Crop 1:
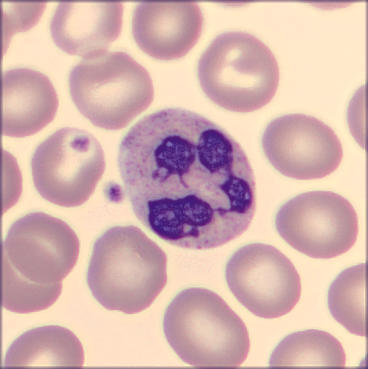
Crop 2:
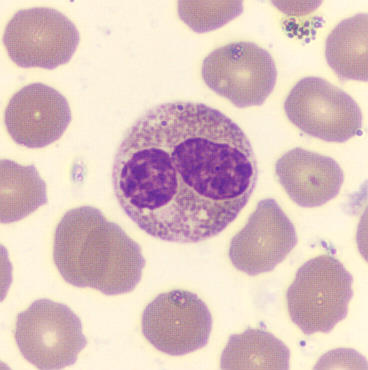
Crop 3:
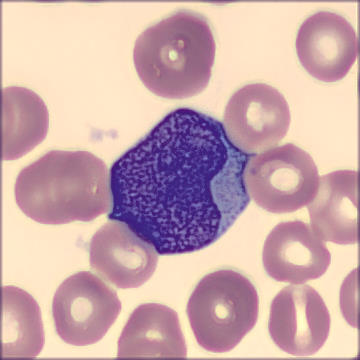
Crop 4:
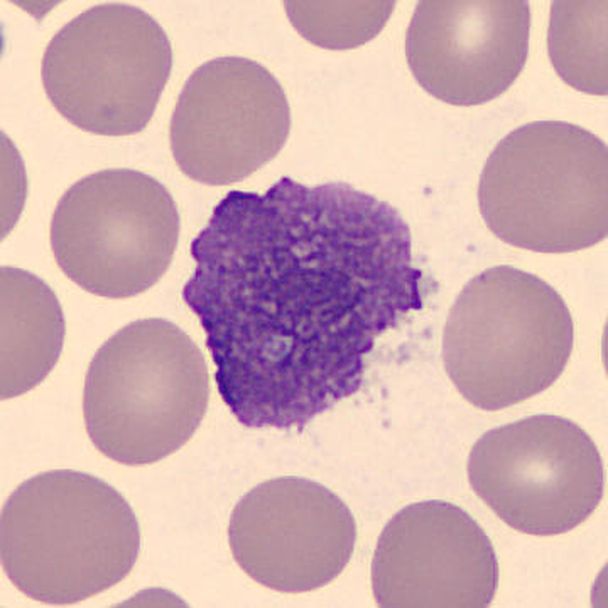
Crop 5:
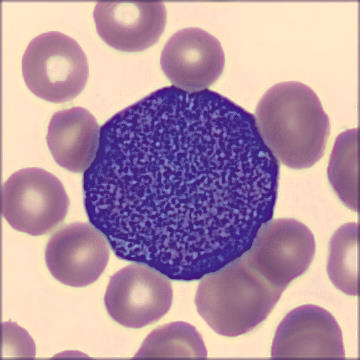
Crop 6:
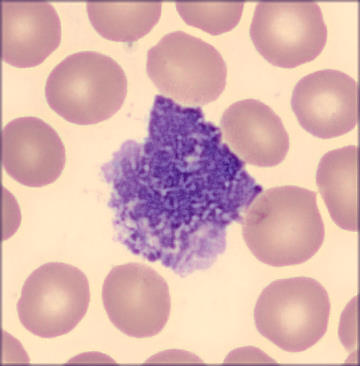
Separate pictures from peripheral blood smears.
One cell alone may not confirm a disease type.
Crop 1: neutrophil
Crop 2: eosinophil
Crop 3: myeloblast
Crop 4: lysed cell
Crop 5: acute promyelocytic leukemia (AML-M3) cell
Crop 6: lysed cell